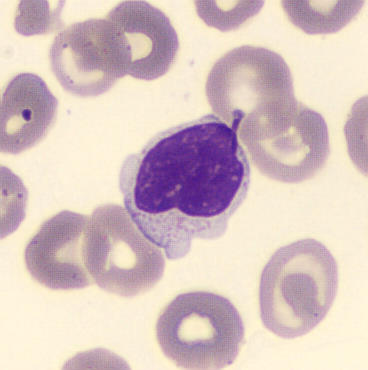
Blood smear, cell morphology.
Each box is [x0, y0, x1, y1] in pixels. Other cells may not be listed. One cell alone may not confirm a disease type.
[118, 115, 253, 259]: large granular lymphocyte